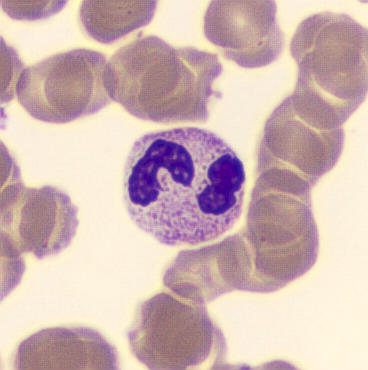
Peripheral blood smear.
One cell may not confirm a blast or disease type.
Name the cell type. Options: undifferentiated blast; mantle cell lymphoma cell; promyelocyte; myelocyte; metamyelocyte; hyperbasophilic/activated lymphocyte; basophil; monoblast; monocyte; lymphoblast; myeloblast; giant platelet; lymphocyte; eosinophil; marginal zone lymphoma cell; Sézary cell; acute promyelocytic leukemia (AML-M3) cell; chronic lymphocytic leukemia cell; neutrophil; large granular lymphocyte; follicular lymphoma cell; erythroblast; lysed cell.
The cell is a neutrophil.